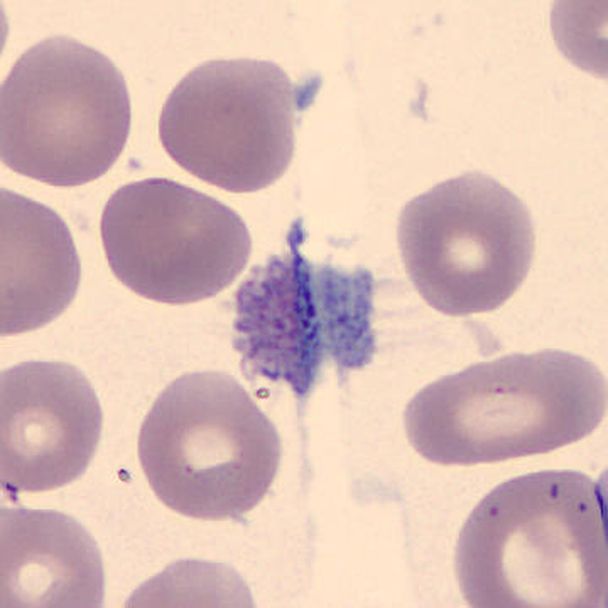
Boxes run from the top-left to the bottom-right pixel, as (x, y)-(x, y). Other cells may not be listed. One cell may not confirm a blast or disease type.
Microscope photo of a blood film.
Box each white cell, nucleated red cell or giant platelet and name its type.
Giant platelet: (230, 232)-(375, 399)